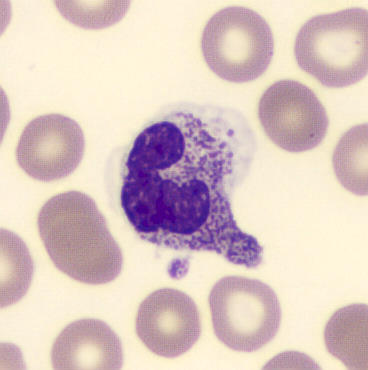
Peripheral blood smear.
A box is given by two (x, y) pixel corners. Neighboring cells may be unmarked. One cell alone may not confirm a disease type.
Neutrophil: (112, 99)-(257, 256)